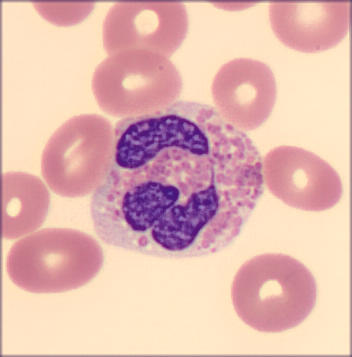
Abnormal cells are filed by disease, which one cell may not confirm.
Stained blood film.
This is an eosinophil.